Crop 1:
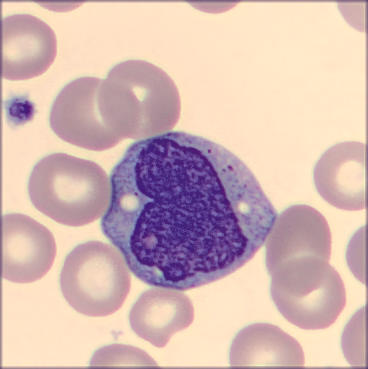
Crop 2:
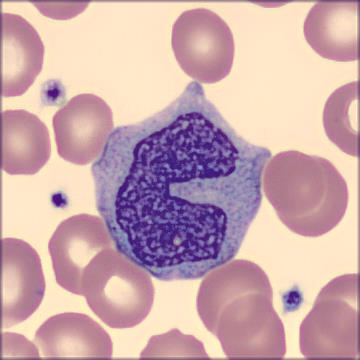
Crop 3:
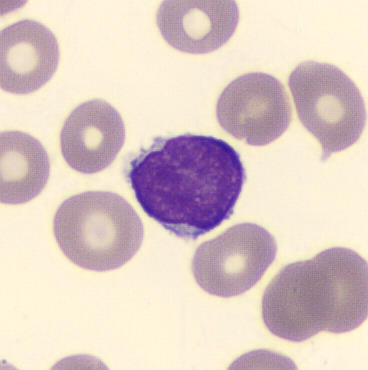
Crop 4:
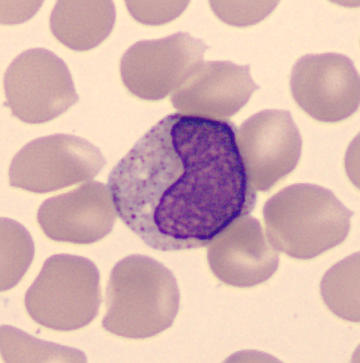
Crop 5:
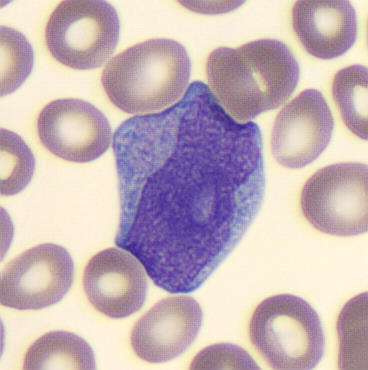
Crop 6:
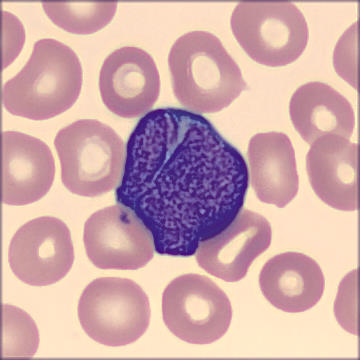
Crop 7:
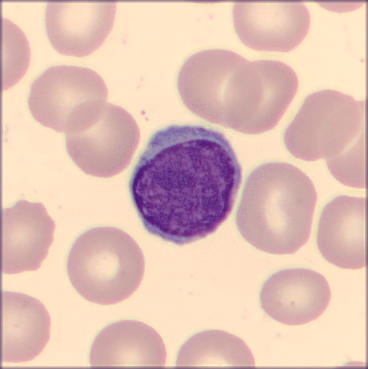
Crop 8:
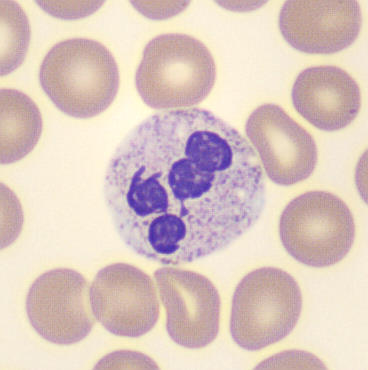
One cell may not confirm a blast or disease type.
Separate pictures from peripheral blood smears.
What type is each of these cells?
Crop 1: monocyte
Crop 2: monocyte
Crop 3: Sézary cell
Crop 4: metamyelocyte
Crop 5: myeloblast
Crop 6: undifferentiated blast
Crop 7: lymphocyte
Crop 8: neutrophil